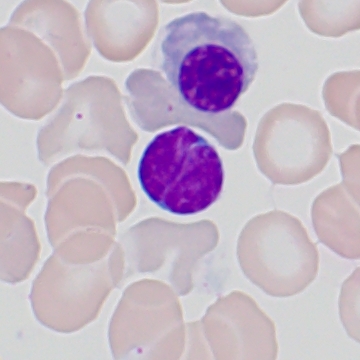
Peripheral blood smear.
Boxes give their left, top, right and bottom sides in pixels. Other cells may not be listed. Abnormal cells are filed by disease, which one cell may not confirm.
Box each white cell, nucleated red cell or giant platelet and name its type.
Follicular lymphoma cell: left=135, top=123, right=227, bottom=217
Erythroblast: left=154, top=5, right=258, bottom=114